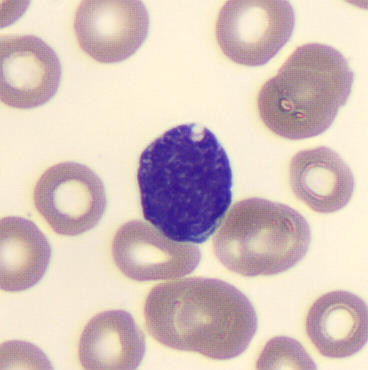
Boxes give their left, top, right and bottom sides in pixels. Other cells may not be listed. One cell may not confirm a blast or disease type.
Peripheral blood smear.
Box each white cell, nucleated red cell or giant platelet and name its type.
Lymphoblast: left=134, top=119, right=236, bottom=245